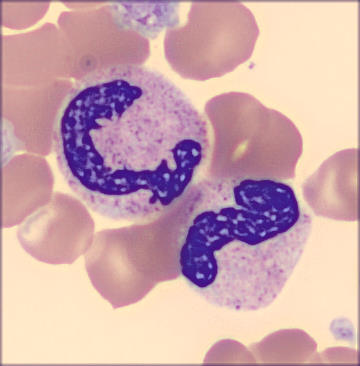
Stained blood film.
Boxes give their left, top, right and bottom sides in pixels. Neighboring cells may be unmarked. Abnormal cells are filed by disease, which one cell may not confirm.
left=54, top=64, right=209, bottom=220: neutrophil
left=176, top=175, right=311, bottom=314: neutrophil